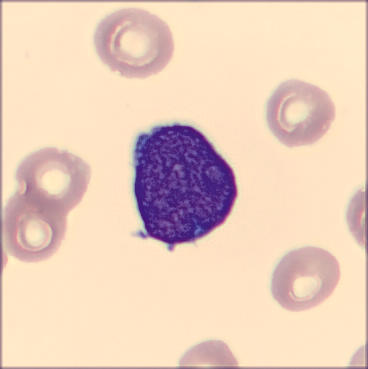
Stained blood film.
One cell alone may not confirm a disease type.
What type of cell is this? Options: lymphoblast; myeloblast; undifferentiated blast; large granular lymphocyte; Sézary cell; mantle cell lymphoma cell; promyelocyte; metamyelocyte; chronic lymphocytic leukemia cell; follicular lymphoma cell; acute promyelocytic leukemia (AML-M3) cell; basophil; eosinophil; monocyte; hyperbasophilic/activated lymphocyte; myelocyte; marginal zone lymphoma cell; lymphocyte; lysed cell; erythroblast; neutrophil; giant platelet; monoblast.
Lymphoblast.